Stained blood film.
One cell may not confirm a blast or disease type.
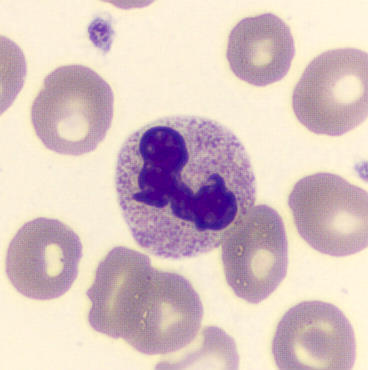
This is a neutrophil.